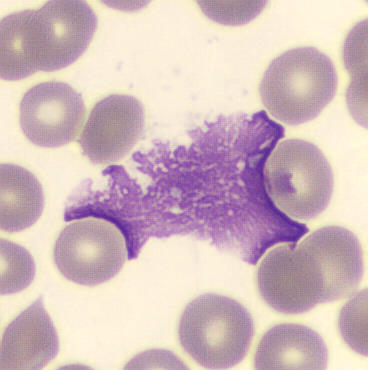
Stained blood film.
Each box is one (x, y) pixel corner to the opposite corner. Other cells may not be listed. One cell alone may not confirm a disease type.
(74, 110) to (315, 266): lysed cell